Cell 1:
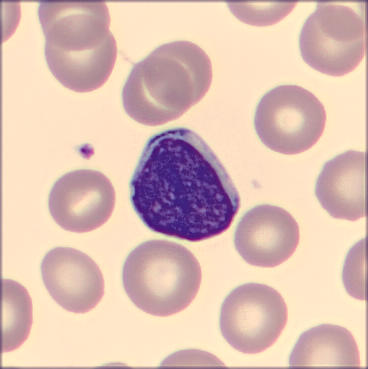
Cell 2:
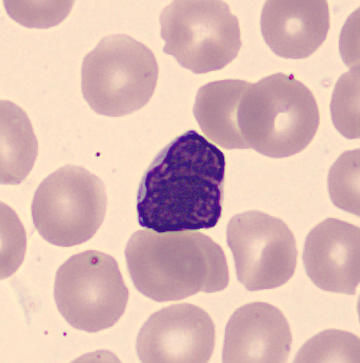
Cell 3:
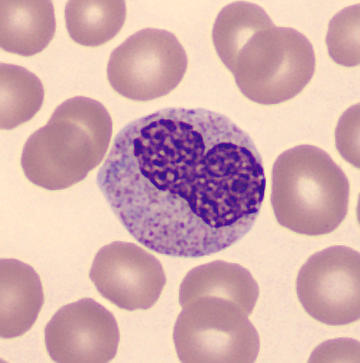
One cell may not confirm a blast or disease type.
Separate pictures from peripheral blood smears.
Cell 1: chronic lymphocytic leukemia cell
Cell 2: follicular lymphoma cell
Cell 3: metamyelocyte